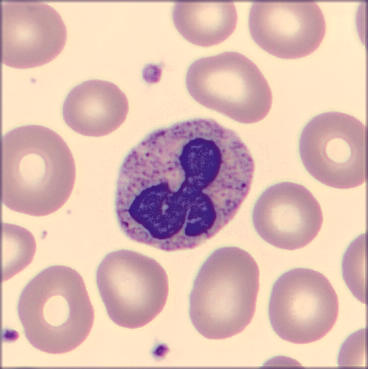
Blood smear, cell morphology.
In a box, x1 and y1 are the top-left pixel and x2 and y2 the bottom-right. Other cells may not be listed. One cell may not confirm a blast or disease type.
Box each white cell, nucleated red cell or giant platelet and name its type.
Neutrophil: x1=111 y1=117 x2=253 y2=253